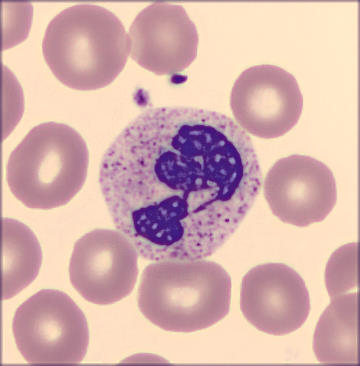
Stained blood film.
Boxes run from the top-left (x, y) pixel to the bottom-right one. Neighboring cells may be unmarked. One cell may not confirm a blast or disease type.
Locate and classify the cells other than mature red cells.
Neutrophil: (97, 104) to (260, 263)